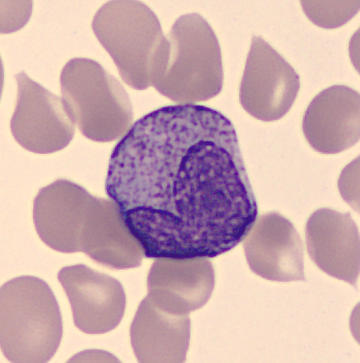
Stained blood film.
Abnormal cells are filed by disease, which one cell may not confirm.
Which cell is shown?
Metamyelocyte.